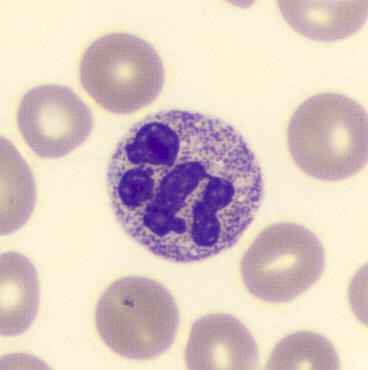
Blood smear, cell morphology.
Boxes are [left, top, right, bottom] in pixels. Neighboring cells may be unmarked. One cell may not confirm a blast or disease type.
Neutrophil: [104, 106, 266, 266]